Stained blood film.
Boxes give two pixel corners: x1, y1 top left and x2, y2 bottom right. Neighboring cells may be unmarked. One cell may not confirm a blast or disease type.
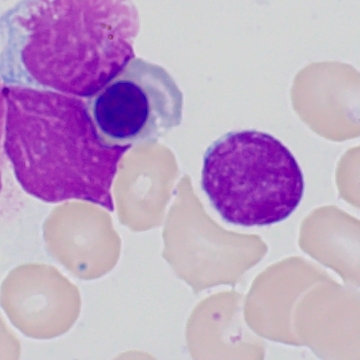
x1=2 y1=121 x2=154 y2=244: lysed cell
x1=82 y1=46 x2=181 y2=136: erythroblast
x1=197 y1=121 x2=307 y2=233: follicular lymphoma cell
3 cells are marked: lysed cell (1), erythroblast (1) and follicular lymphoma cell (1).